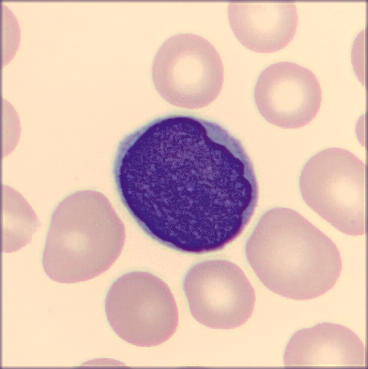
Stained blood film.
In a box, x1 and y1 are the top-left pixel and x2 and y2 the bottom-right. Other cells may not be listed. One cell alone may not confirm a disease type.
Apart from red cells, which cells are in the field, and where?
Sézary cell: x1=113 y1=112 x2=258 y2=254